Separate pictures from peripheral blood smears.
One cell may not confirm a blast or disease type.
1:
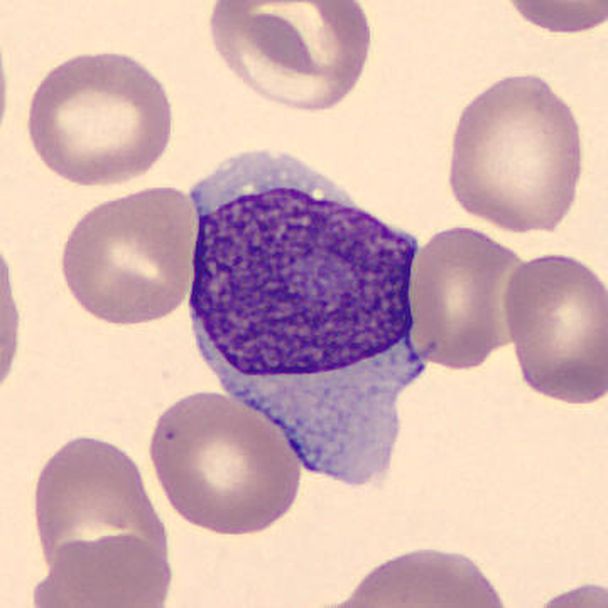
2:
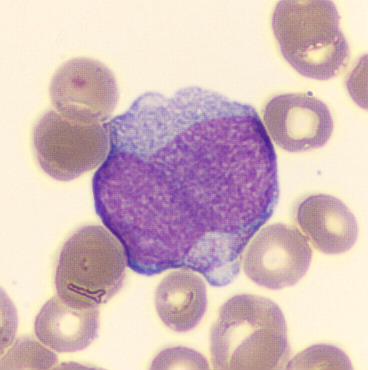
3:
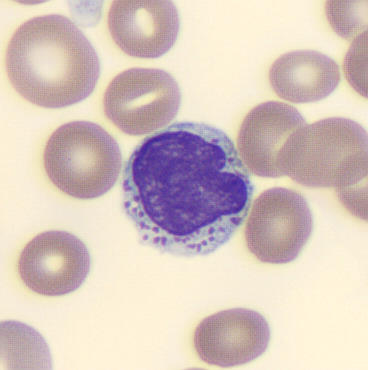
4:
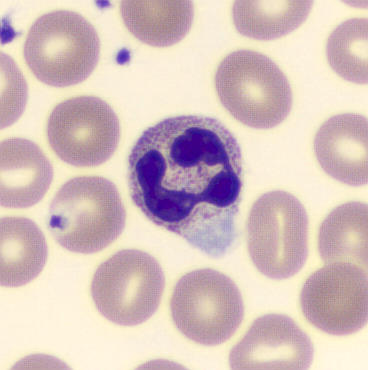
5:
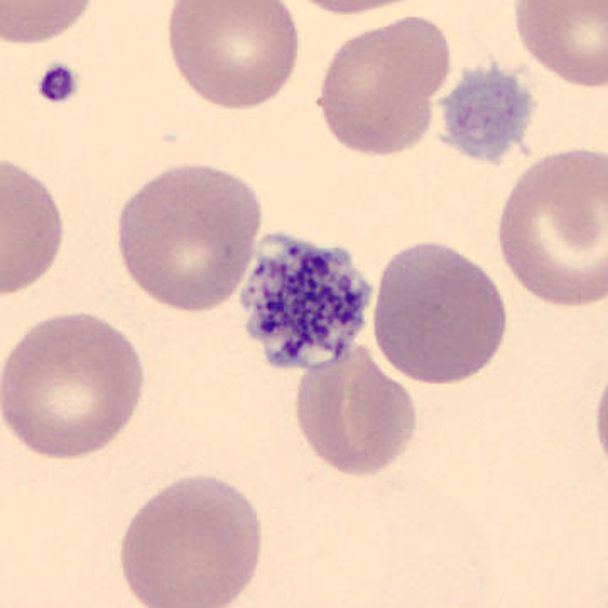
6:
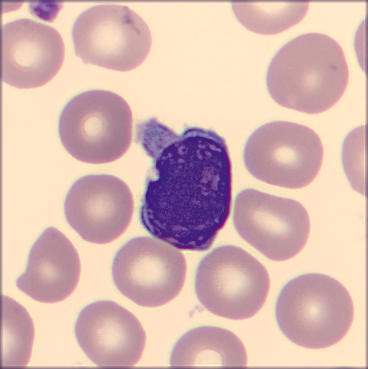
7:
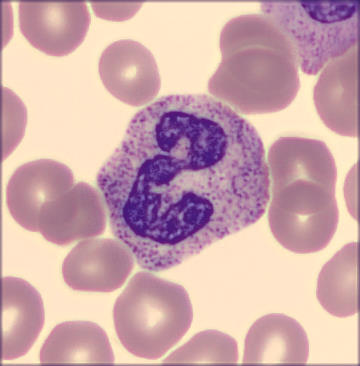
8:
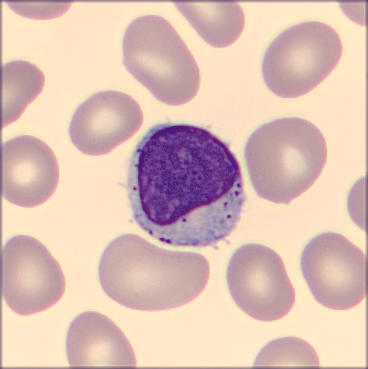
1: myeloblast
2: acute promyelocytic leukemia (AML-M3) cell
3: large granular lymphocyte
4: neutrophil
5: giant platelet
6: Sézary cell
7: neutrophil
8: large granular lymphocyte